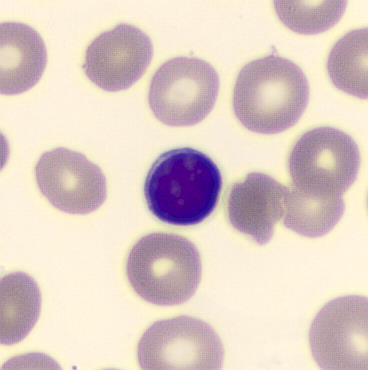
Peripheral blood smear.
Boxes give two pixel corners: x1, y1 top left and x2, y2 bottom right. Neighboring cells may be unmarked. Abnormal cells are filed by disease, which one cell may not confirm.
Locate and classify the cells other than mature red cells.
Chronic lymphocytic leukemia cell: x1=140 y1=142 x2=224 y2=228